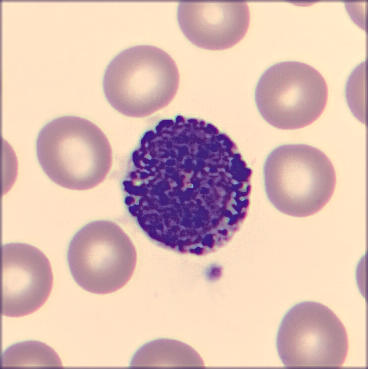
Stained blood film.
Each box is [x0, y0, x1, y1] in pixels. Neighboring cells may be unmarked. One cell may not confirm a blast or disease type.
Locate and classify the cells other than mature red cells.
Basophil: [120, 113, 254, 258]